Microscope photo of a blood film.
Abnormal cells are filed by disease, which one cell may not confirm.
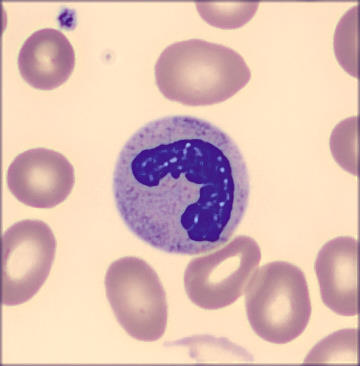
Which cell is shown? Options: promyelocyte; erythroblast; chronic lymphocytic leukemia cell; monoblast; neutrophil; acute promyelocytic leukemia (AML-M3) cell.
Neutrophil.